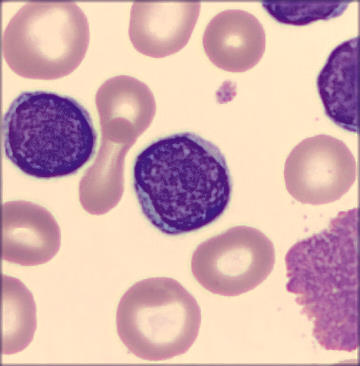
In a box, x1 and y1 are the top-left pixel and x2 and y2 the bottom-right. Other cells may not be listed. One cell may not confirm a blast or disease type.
Stained blood film.
3 cells are marked: chronic lymphocytic leukemia cell (2) and lysed cell (1).
x1=1 y1=87 x2=95 y2=180: chronic lymphocytic leukemia cell
x1=130 y1=130 x2=233 y2=237: chronic lymphocytic leukemia cell
x1=278 y1=211 x2=360 y2=341: lysed cell